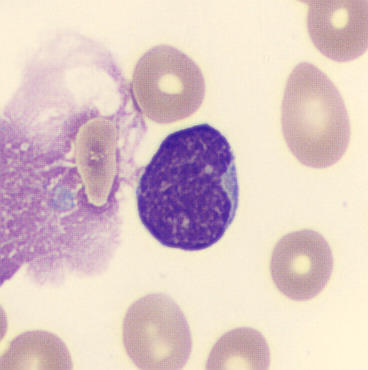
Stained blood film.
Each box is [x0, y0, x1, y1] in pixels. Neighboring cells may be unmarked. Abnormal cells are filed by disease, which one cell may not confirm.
Lysed cell: [3, 89, 119, 291]
Mantle cell lymphoma cell: [133, 120, 242, 252]